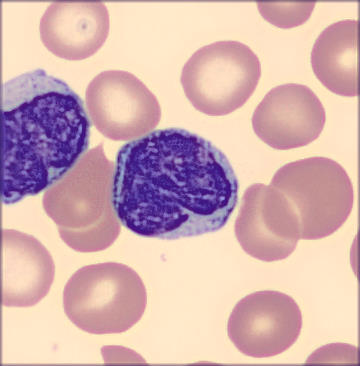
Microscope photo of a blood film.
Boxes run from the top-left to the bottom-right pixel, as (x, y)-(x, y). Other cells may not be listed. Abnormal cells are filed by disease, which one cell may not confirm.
Follicular lymphoma cell: (108, 124)-(240, 242)